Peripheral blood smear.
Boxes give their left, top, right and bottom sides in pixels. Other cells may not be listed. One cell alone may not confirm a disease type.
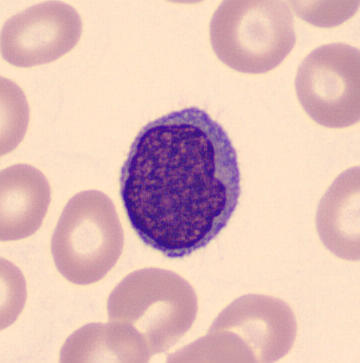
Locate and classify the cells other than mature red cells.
Marginal zone lymphoma cell: left=118, top=106, right=244, bottom=258